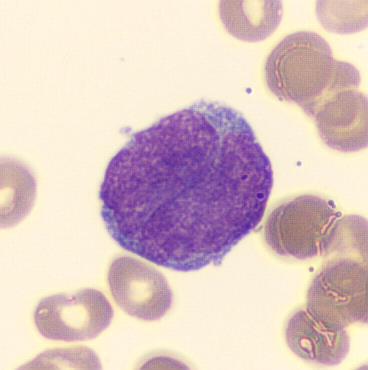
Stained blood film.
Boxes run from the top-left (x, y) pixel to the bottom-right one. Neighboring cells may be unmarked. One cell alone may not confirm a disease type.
(96, 98) to (276, 275): acute promyelocytic leukemia (AML-M3) cell